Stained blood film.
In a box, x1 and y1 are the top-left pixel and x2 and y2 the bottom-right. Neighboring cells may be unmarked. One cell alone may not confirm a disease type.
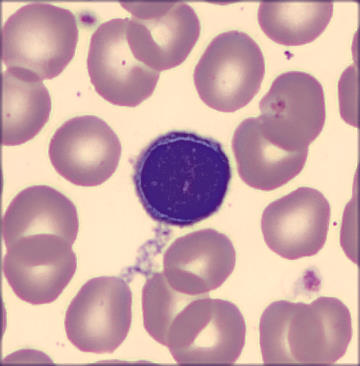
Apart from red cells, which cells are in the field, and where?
Large granular lymphocyte: x1=131 y1=125 x2=231 y2=227